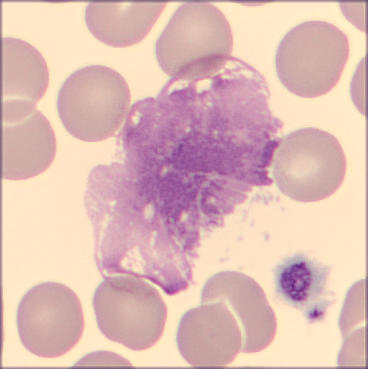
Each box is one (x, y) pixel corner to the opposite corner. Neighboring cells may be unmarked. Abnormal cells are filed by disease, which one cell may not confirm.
Microscope photo of a blood film.
Lysed cell: (117, 52) to (278, 284)